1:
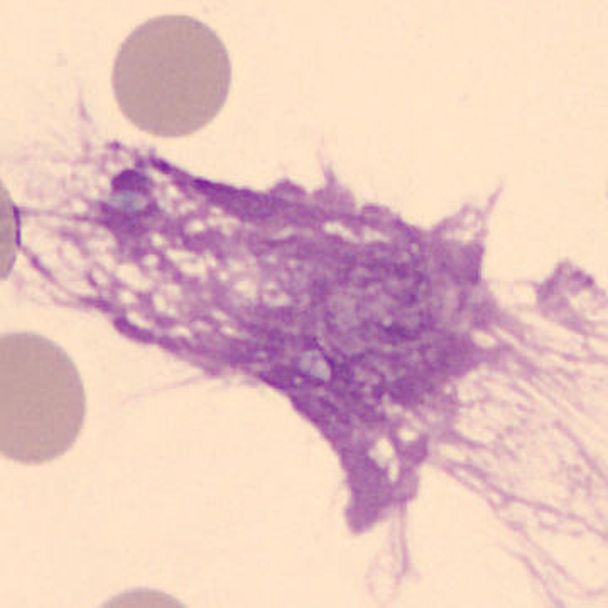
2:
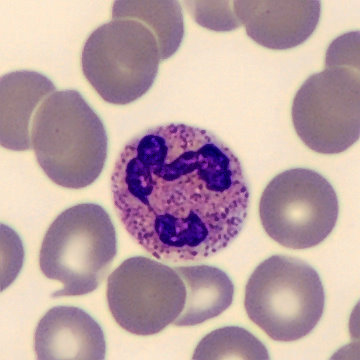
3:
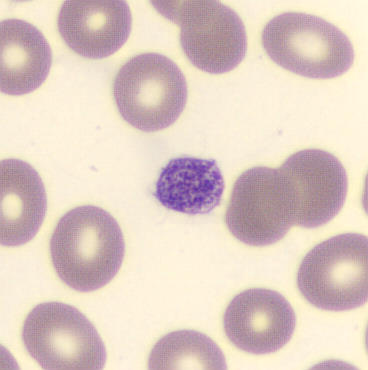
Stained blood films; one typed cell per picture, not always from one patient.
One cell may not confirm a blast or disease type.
1: lysed cell
2: neutrophil
3: giant platelet